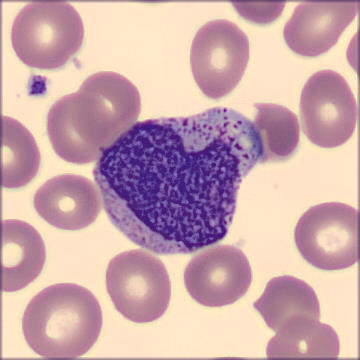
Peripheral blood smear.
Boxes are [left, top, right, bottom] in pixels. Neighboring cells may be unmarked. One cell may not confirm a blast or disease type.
Acute promyelocytic leukemia (AML-M3) cell: [92, 106, 259, 256]